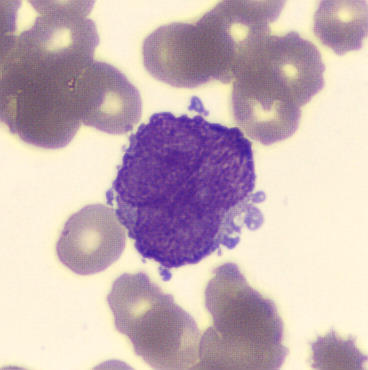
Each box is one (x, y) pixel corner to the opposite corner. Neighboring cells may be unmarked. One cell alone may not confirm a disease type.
Microscope photo of a blood film.
Acute promyelocytic leukemia (AML-M3) cell: (105, 107) to (264, 268)